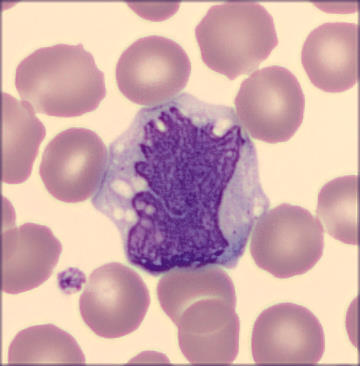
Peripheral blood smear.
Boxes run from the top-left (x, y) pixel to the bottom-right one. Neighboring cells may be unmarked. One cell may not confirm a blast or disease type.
(91, 92) to (262, 279): monocyte